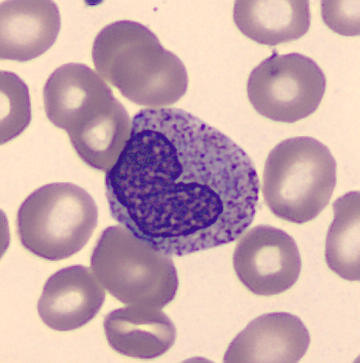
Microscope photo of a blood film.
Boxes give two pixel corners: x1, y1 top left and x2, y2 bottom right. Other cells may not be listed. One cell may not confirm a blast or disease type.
Metamyelocyte: x1=103 y1=104 x2=260 y2=256